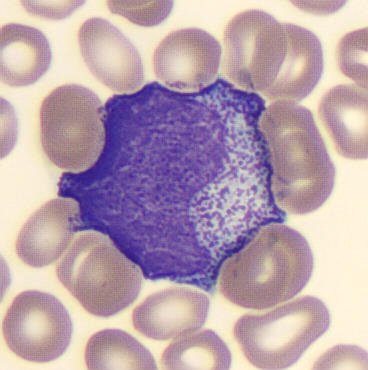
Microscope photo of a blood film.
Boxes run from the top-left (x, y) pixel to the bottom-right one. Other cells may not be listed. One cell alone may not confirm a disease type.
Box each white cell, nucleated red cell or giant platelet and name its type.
Promyelocyte: (59, 68) to (286, 293)